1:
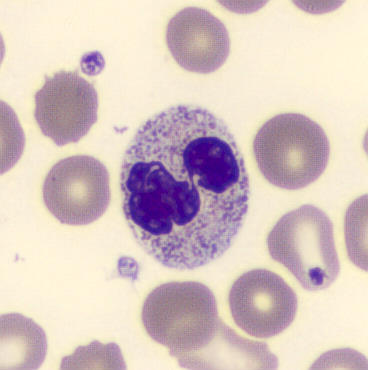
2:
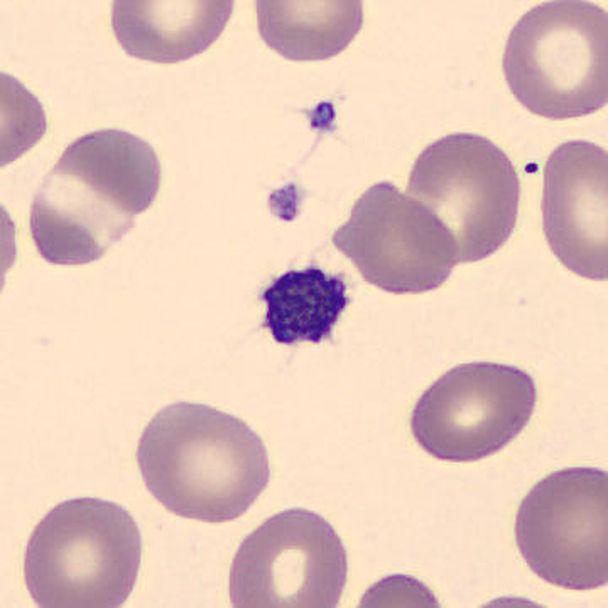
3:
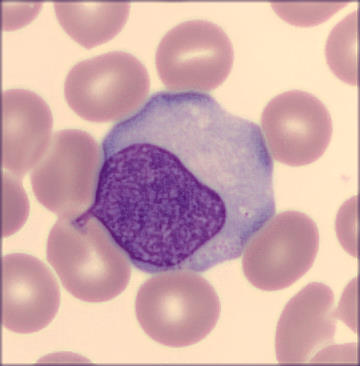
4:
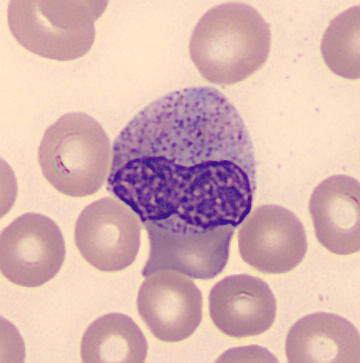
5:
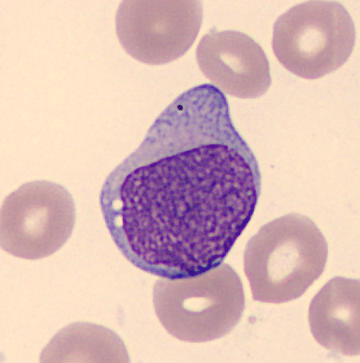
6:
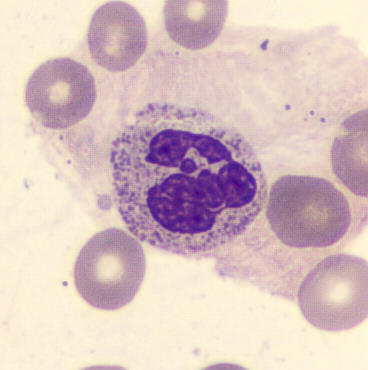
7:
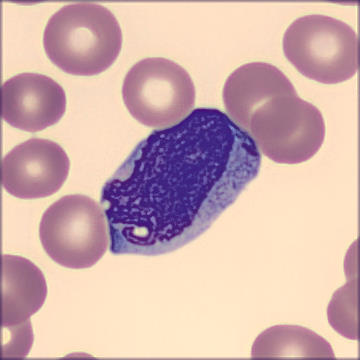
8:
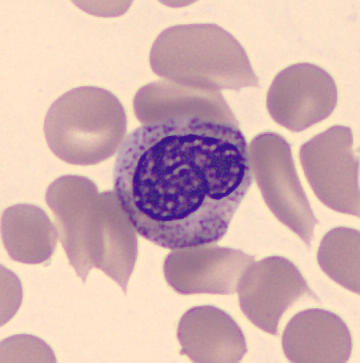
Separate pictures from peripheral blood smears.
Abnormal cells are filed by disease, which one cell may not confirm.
1: neutrophil
2: giant platelet
3: hyperbasophilic/activated lymphocyte
4: metamyelocyte
5: monoblast
6: neutrophil
7: myeloblast
8: metamyelocyte